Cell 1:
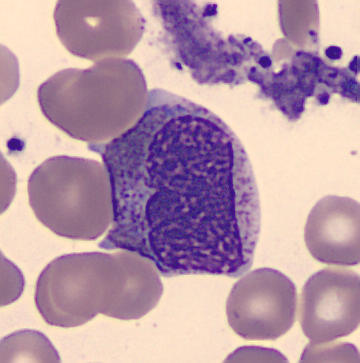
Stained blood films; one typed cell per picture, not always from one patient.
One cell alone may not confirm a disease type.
Promyelocyte.
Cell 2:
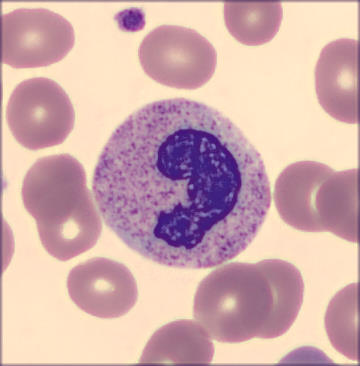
Neutrophil.